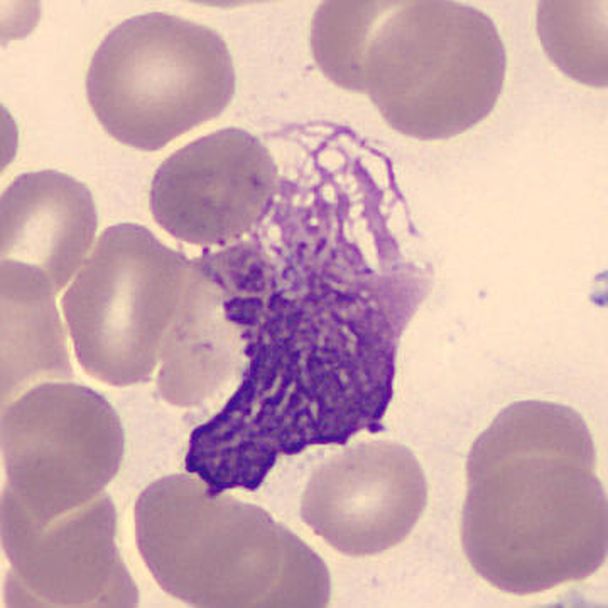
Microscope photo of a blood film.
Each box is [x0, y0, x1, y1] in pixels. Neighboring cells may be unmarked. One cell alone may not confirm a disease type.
Lysed cell: [160, 122, 428, 495]